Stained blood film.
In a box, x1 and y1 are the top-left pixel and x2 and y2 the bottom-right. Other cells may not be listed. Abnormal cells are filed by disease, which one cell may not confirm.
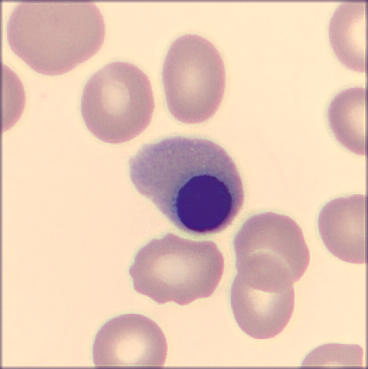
x1=129 y1=133 x2=244 y2=234: erythroblast